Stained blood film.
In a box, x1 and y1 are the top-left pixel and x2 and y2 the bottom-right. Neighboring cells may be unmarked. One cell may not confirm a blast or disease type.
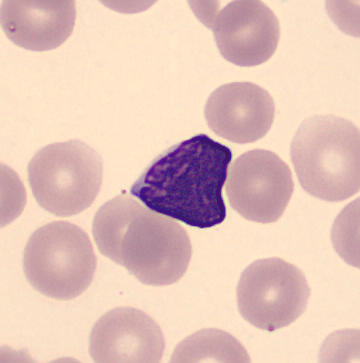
Follicular lymphoma cell: x1=132 y1=133 x2=231 y2=228